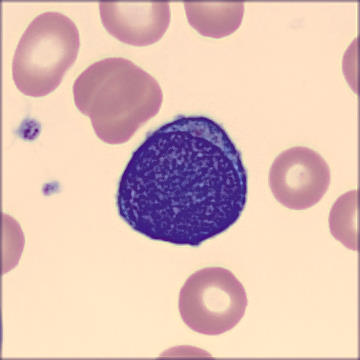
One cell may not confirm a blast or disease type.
Peripheral blood smear.
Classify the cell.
Acute promyelocytic leukemia (AML-M3) cell.